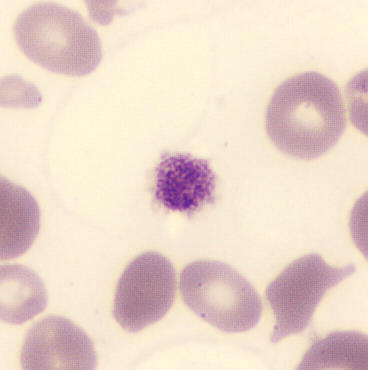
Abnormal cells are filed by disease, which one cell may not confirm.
Blood smear, cell morphology.
The cell is a giant platelet.